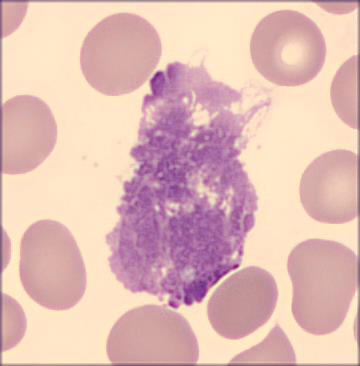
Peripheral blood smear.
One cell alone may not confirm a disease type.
Cell type: lysed cell.